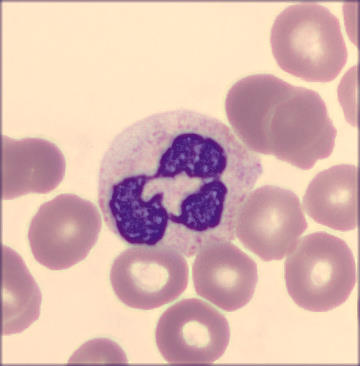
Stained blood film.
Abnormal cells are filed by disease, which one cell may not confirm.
The cell is a neutrophil.